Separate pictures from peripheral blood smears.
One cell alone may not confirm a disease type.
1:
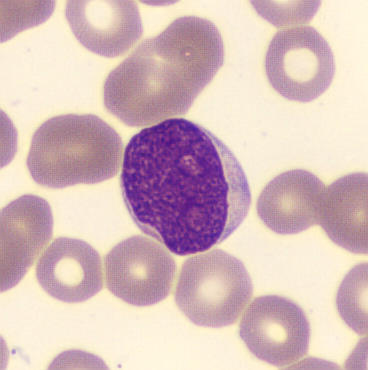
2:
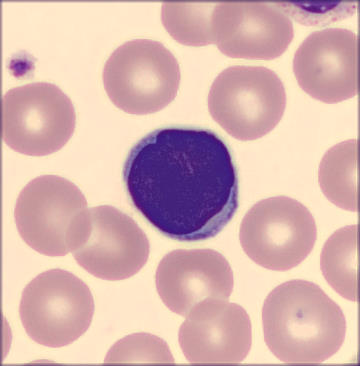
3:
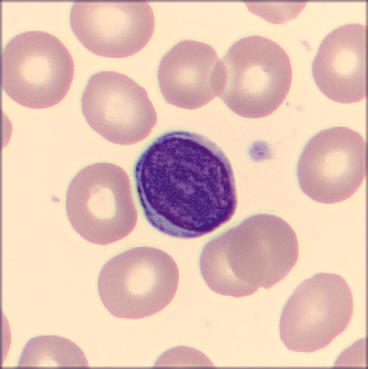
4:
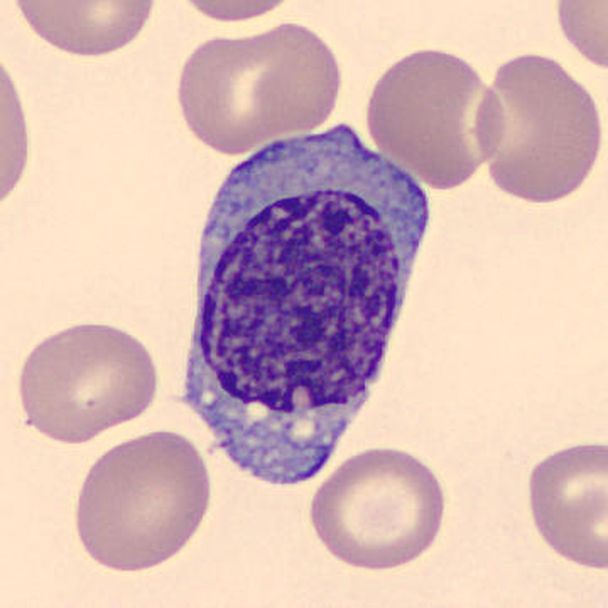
1: myeloblast
2: Sézary cell
3: lymphocyte
4: monoblast